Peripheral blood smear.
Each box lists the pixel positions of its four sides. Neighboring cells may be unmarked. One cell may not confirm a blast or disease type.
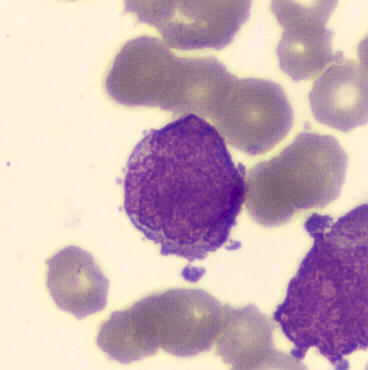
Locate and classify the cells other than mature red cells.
Acute promyelocytic leukemia (AML-M3) cell: left=119, top=114, right=248, bottom=260
Acute promyelocytic leukemia (AML-M3) cell: left=262, top=205, right=349, bottom=362